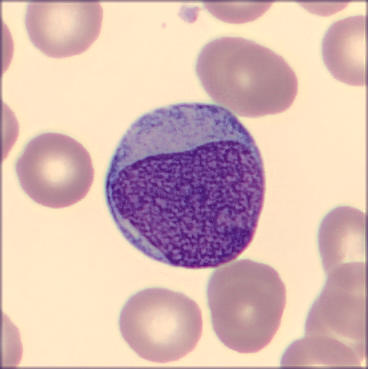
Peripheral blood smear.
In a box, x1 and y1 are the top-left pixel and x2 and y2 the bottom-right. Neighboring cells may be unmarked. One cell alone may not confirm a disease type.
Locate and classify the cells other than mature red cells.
Myeloblast: x1=102 y1=101 x2=267 y2=271